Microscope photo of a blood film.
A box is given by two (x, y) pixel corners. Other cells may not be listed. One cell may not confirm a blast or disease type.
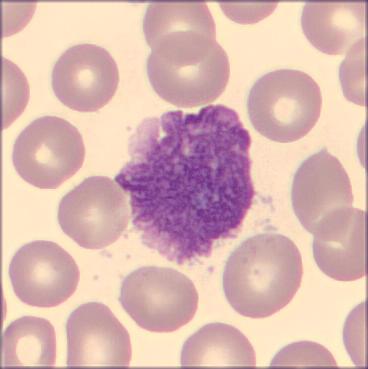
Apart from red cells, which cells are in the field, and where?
Lysed cell: (115, 103)-(256, 263)